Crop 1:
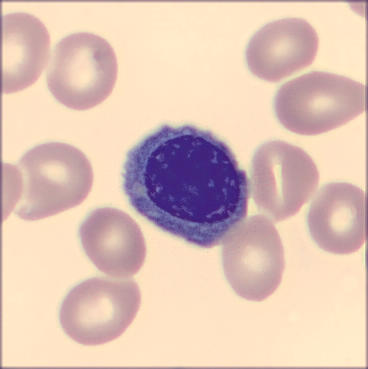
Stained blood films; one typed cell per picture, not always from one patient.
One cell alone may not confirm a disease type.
Erythroblast.
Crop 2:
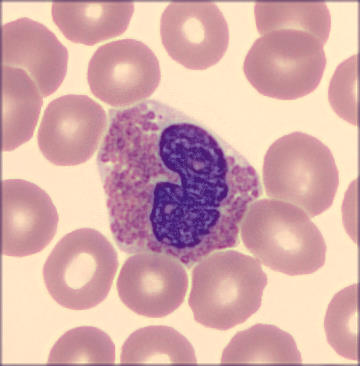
Eosinophil.
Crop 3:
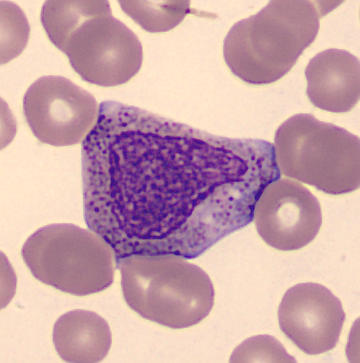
Promyelocyte.